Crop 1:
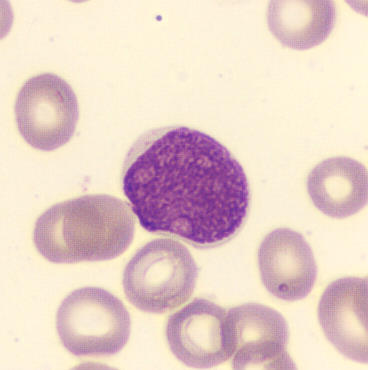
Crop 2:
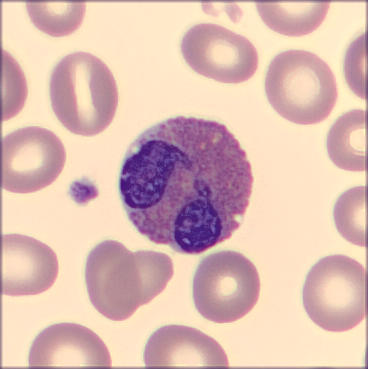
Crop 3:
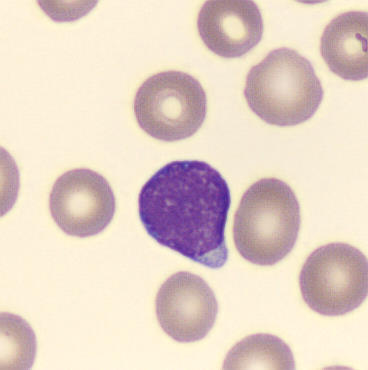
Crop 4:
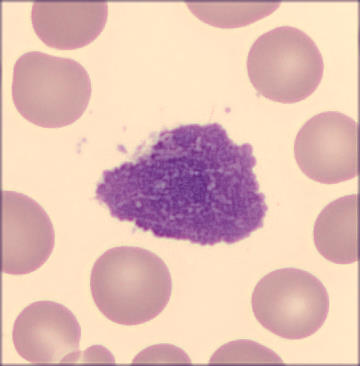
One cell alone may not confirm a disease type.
Separate pictures from peripheral blood smears.
Crop 1: lymphoblast
Crop 2: eosinophil
Crop 3: lymphoblast
Crop 4: lysed cell